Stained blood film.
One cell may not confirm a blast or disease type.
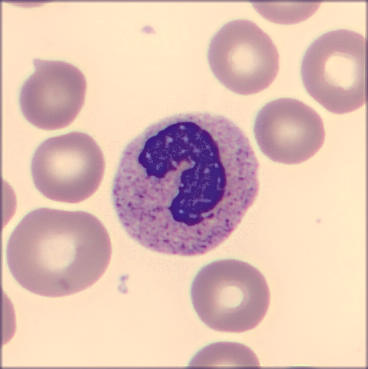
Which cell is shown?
Neutrophil.